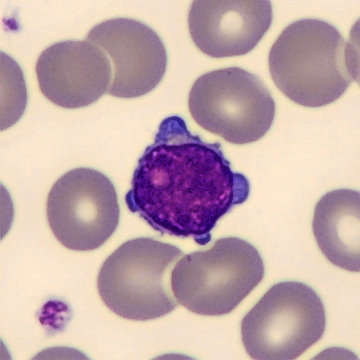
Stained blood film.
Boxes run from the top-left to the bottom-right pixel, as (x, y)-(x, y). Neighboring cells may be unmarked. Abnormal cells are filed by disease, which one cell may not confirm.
(125, 115)-(242, 243): lymphocyte